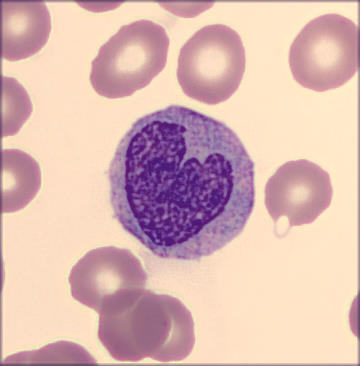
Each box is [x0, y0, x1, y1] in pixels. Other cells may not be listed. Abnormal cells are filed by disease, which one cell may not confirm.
Peripheral blood smear.
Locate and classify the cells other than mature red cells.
Monocyte: [107, 104, 256, 260]